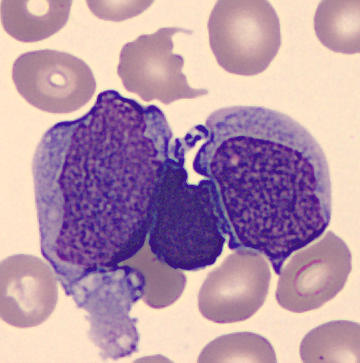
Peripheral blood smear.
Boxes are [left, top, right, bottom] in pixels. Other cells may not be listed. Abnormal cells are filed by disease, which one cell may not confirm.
[0, 87, 150, 340]: myeloblast
[193, 101, 333, 261]: myeloblast